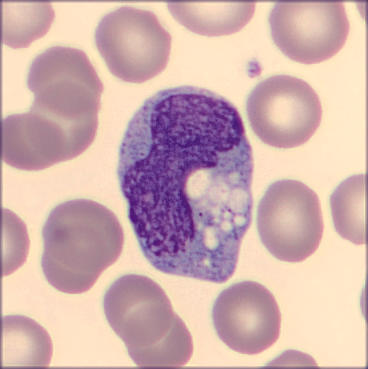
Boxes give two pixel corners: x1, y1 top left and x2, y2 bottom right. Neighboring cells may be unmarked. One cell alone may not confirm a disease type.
Stained blood film.
x1=115 y1=84 x2=256 y2=286: monocyte